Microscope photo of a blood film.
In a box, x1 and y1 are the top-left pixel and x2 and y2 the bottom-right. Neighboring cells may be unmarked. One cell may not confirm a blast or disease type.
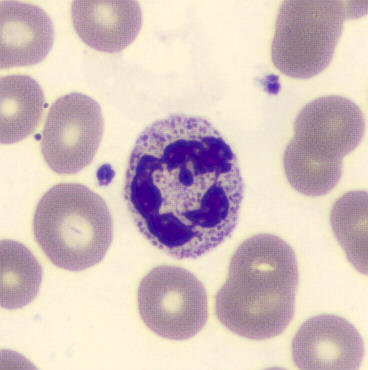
x1=123 y1=111 x2=248 y2=262: neutrophil